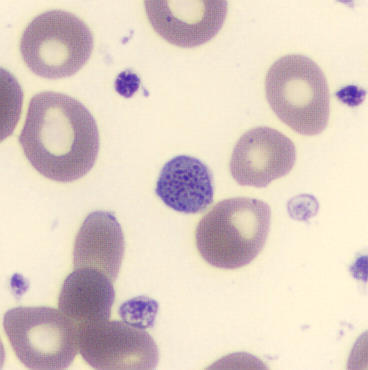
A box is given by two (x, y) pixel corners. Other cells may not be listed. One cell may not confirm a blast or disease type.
Microscope photo of a blood film.
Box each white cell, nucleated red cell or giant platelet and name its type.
Giant platelet: (137, 140)-(212, 222)